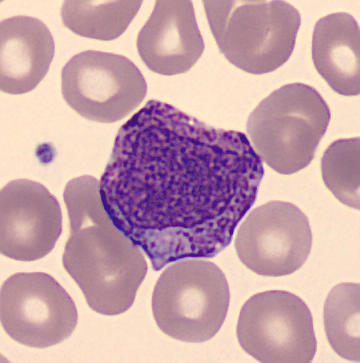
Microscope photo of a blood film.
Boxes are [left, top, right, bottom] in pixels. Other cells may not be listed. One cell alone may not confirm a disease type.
Promyelocyte: [97, 98, 264, 272]